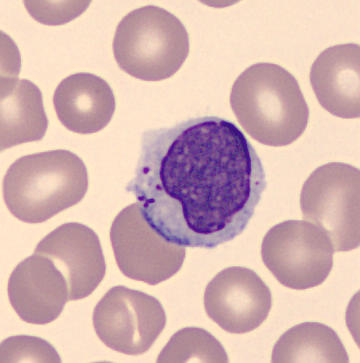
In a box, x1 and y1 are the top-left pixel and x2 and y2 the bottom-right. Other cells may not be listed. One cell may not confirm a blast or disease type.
Microscope photo of a blood film.
Large granular lymphocyte: x1=129 y1=114 x2=265 y2=250